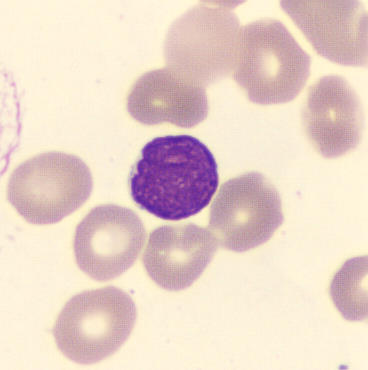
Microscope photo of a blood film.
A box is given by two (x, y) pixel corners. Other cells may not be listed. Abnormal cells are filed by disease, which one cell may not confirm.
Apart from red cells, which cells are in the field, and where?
Follicular lymphoma cell: (126, 131)-(221, 221)